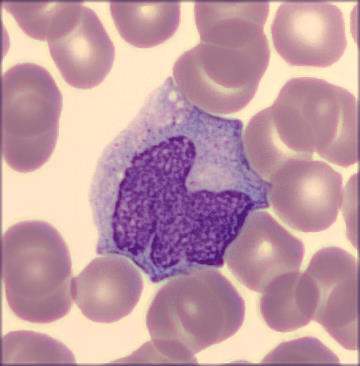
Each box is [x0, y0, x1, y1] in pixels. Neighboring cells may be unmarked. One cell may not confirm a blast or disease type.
Microscope photo of a blood film.
[88, 79, 264, 283]: monocyte